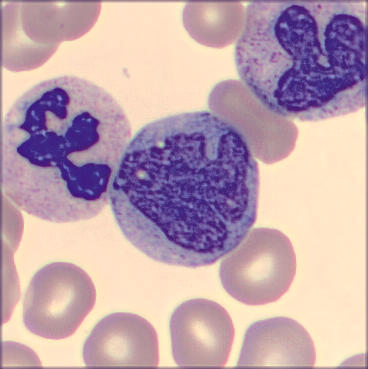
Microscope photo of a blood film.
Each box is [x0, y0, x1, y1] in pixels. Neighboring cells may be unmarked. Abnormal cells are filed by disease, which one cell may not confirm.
Neutrophil: [0, 61, 110, 218]
Monocyte: [109, 109, 261, 268]